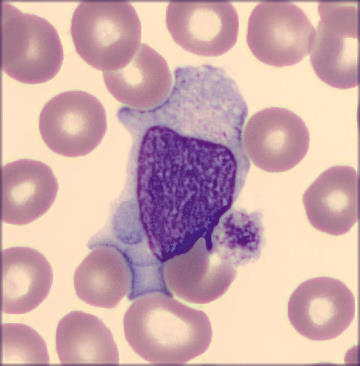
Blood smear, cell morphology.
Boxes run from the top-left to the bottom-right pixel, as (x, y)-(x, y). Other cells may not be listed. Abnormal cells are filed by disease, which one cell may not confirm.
Hyperbasophilic/activated lymphocyte: (112, 62)-(252, 291)